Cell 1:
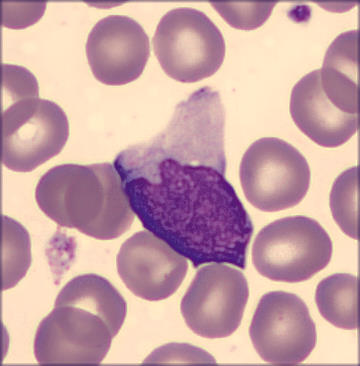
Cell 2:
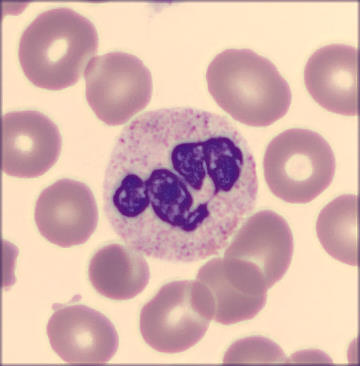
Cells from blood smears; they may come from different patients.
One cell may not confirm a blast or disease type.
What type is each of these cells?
Cell 1: hyperbasophilic/activated lymphocyte
Cell 2: neutrophil